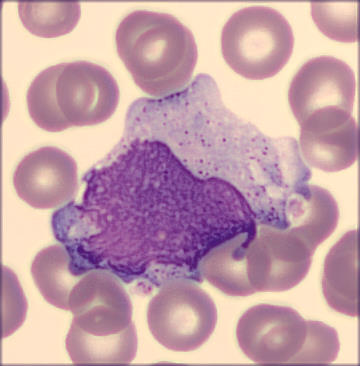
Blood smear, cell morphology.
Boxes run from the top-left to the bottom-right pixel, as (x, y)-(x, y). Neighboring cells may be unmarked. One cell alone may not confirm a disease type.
Monocyte: (51, 79)-(294, 293)